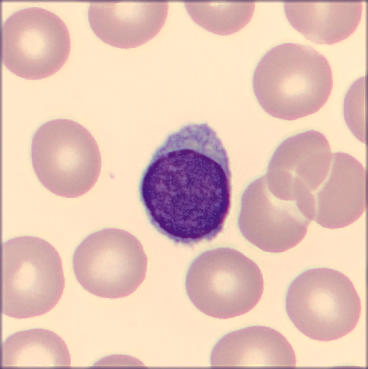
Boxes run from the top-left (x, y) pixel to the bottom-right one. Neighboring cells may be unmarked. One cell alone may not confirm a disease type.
Peripheral blood smear.
Lymphocyte: (137, 121) to (233, 245)